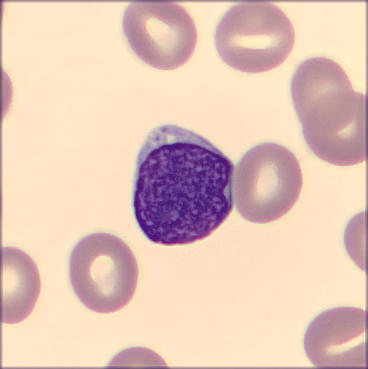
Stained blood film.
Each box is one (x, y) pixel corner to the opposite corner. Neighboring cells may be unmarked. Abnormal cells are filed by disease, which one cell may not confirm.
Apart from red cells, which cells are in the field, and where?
Lymphocyte: (131, 122) to (233, 246)